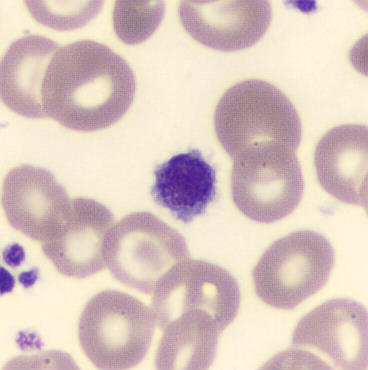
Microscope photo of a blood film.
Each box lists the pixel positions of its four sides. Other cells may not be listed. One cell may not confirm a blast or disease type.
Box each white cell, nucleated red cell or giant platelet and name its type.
Giant platelet: left=150, top=150, right=218, bottom=219